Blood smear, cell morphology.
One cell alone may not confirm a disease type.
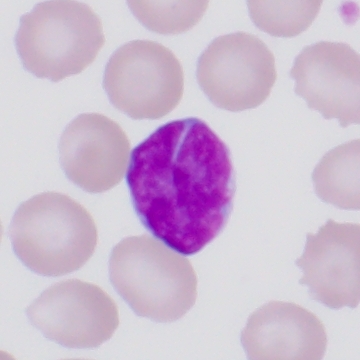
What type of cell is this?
This is a follicular lymphoma cell.